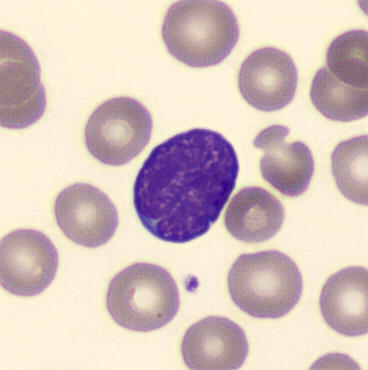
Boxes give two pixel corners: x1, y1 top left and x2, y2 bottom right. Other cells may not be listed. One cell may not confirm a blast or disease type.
Peripheral blood smear.
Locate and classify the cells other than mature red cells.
Lymphoblast: x1=130 y1=123 x2=241 y2=245